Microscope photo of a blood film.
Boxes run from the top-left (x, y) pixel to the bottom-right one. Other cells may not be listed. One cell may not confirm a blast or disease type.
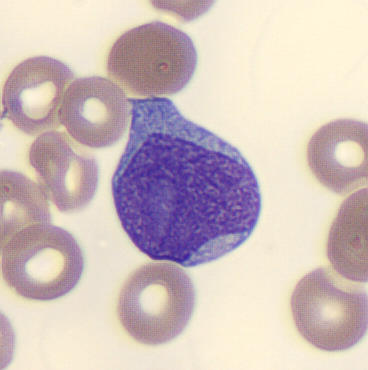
Myeloblast: (107, 91) to (268, 271)